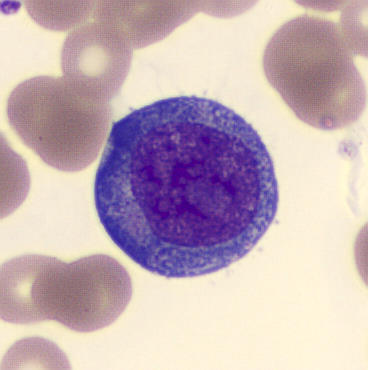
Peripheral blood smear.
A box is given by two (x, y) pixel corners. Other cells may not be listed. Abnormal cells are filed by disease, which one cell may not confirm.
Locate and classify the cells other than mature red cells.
Monoblast: (91, 90)-(282, 280)